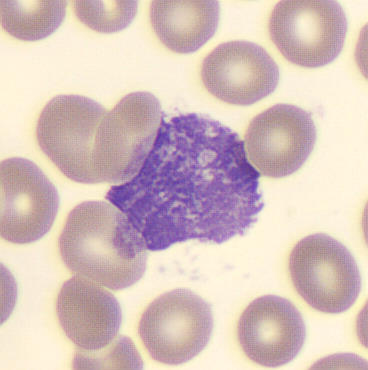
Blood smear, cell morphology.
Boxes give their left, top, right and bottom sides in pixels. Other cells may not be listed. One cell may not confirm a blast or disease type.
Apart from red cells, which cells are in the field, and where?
Lysed cell: left=104, top=106, right=265, bottom=254